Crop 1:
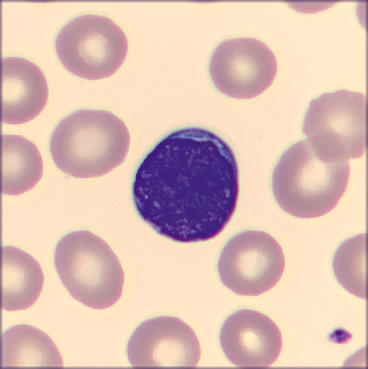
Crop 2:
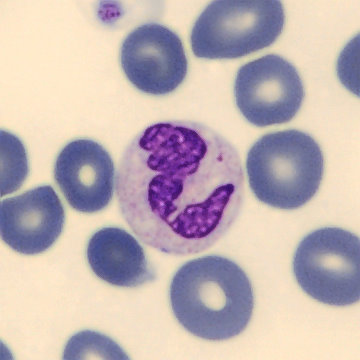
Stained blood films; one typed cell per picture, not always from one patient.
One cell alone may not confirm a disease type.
Crop 1: lymphoblast
Crop 2: neutrophil